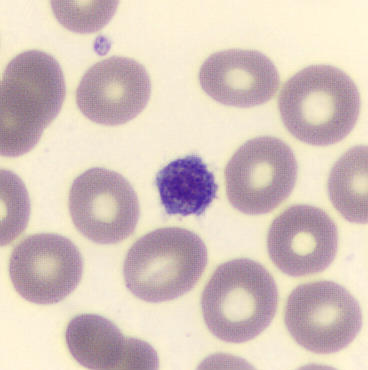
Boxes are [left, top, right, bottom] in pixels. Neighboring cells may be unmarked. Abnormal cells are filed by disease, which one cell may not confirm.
Microscope photo of a blood film.
[152, 153, 219, 220]: giant platelet